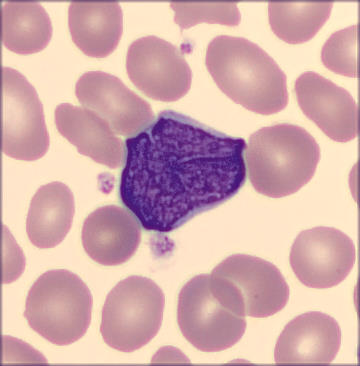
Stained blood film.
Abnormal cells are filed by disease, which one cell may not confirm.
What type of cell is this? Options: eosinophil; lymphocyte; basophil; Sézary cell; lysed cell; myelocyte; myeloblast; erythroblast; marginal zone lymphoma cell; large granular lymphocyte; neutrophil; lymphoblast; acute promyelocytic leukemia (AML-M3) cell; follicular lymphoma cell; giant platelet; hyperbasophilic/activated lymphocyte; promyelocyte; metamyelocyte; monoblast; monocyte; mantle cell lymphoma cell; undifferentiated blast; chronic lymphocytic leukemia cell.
Lymphoblast.